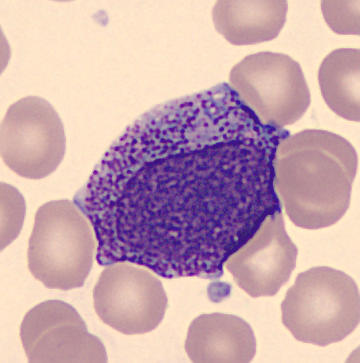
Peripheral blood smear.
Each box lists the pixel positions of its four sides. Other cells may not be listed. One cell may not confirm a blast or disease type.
left=77, top=83, right=282, bottom=283: promyelocyte